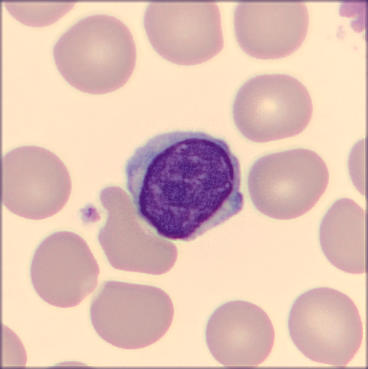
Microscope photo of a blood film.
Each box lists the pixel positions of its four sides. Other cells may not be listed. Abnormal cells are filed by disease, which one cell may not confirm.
left=126, top=127, right=243, bottom=240: chronic lymphocytic leukemia cell